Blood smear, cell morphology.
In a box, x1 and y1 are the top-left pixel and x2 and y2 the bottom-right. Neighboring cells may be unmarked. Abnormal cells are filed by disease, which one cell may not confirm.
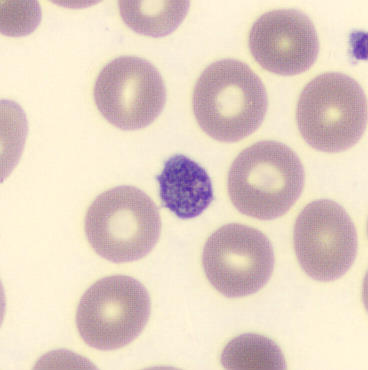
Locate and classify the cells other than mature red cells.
Giant platelet: x1=141 y1=142 x2=243 y2=231